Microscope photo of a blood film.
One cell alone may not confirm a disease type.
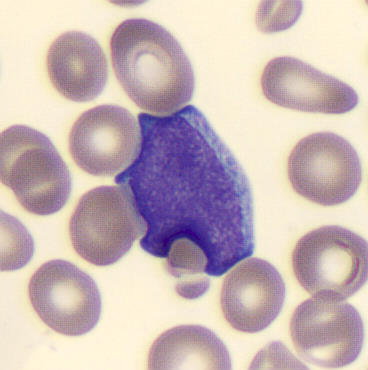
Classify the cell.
This is an undifferentiated blast.